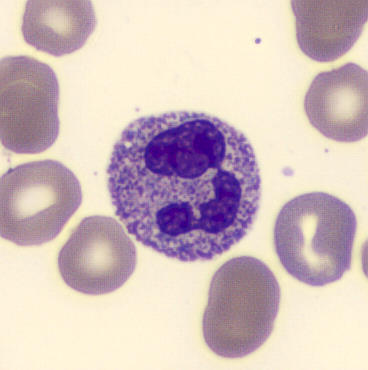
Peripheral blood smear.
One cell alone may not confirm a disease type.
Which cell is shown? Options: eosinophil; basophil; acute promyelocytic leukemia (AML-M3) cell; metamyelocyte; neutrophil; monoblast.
Neutrophil.